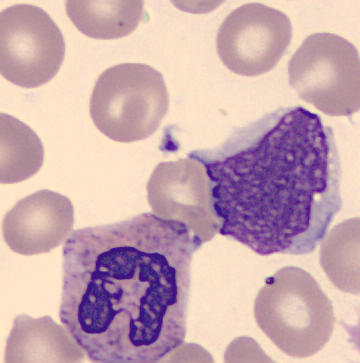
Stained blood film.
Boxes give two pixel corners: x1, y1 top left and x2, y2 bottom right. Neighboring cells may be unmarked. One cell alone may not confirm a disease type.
x1=191 y1=105 x2=329 y2=256: mantle cell lymphoma cell